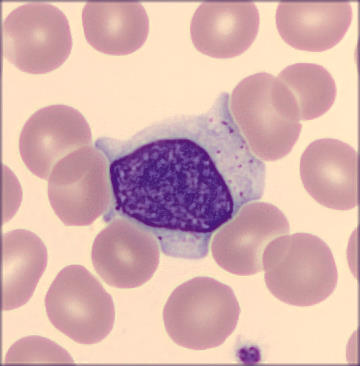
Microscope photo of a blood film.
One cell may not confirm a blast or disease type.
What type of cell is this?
This is a large granular lymphocyte.